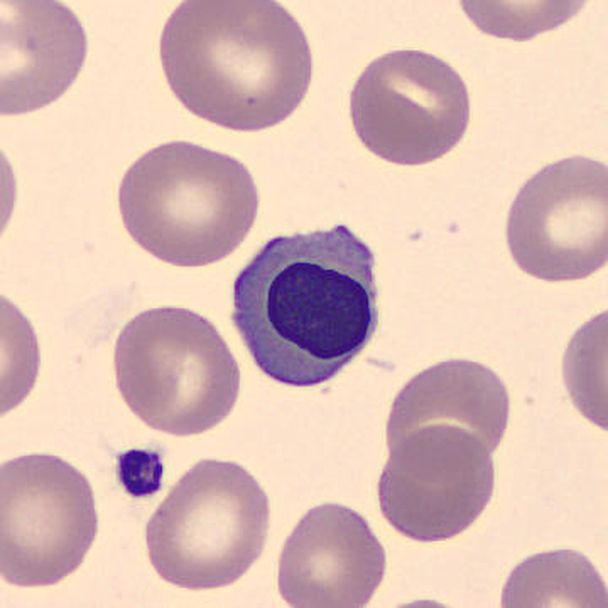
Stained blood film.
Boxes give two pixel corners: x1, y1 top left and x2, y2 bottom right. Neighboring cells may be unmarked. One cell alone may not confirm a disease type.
Erythroblast: x1=234 y1=224 x2=380 y2=387